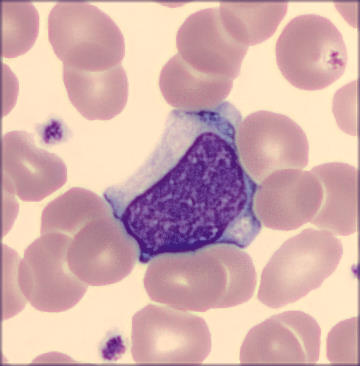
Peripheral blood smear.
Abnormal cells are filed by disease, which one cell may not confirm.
Classified as a hyperbasophilic/activated lymphocyte.